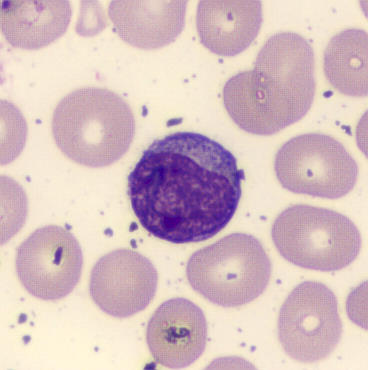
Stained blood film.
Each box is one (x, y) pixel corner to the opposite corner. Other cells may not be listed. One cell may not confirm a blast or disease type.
Lymphoblast: (126, 129) to (245, 245)